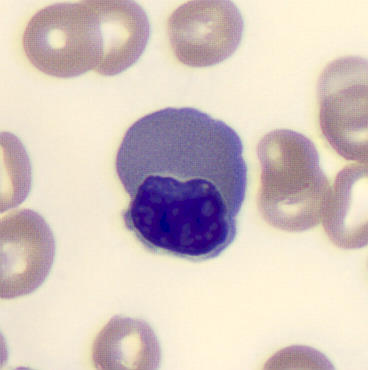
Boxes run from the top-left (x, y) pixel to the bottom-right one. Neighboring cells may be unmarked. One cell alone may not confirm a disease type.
Blood smear, cell morphology.
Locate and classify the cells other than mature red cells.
Erythroblast: (113, 103) to (251, 261)